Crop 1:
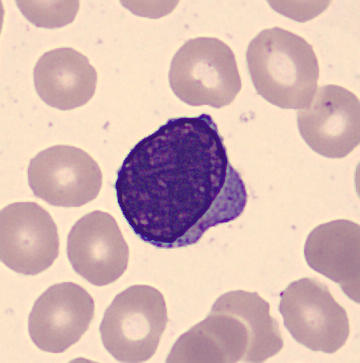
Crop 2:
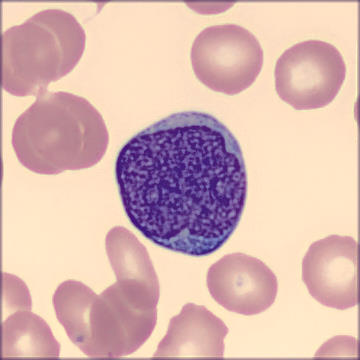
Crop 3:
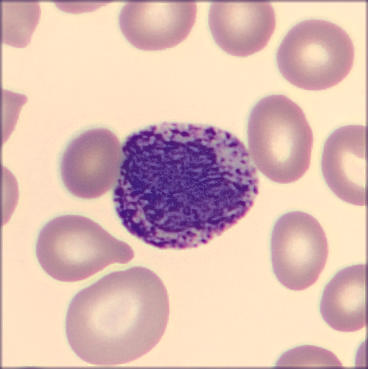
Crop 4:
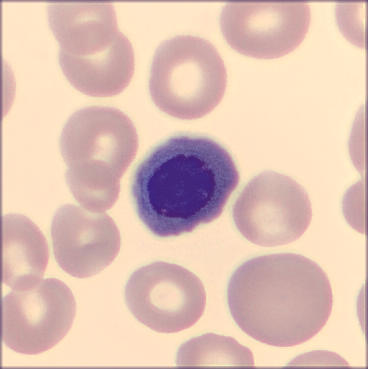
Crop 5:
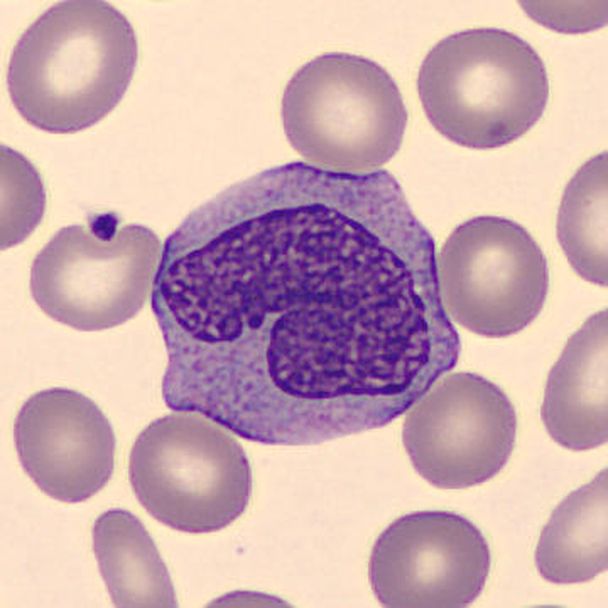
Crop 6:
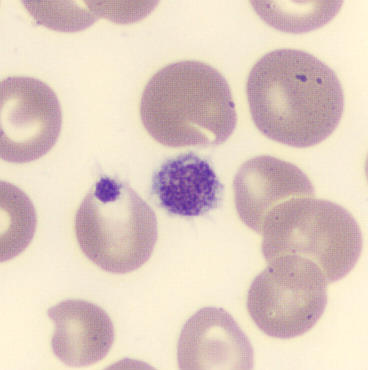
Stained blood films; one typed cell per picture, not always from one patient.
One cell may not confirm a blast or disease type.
Crop 1: Sézary cell
Crop 2: undifferentiated blast
Crop 3: basophil
Crop 4: erythroblast
Crop 5: monocyte
Crop 6: giant platelet